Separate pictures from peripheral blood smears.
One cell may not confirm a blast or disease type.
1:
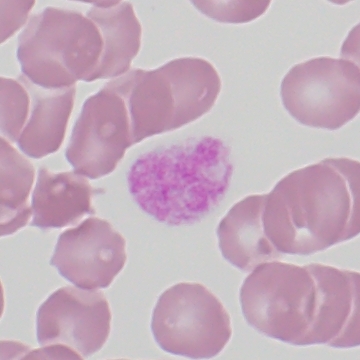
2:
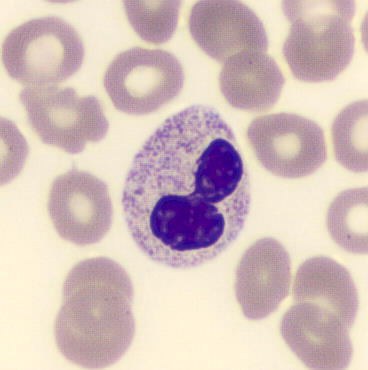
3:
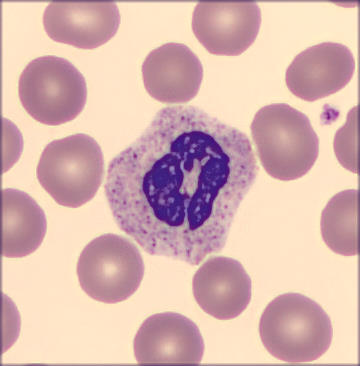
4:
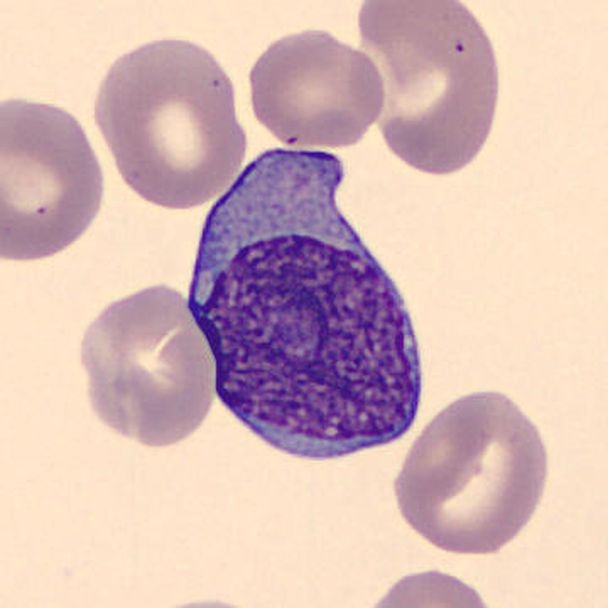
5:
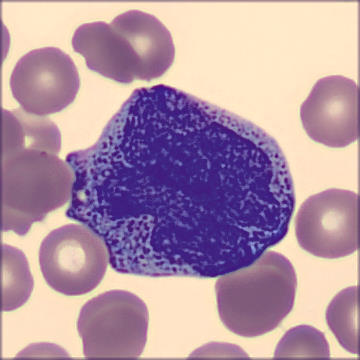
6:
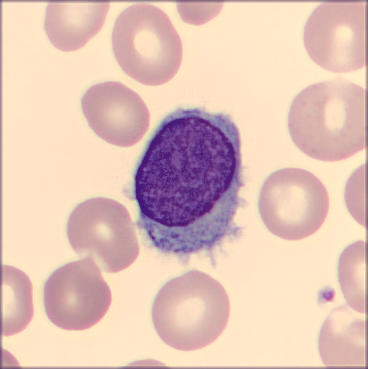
1: giant platelet
2: neutrophil
3: neutrophil
4: myeloblast
5: acute promyelocytic leukemia (AML-M3) cell
6: marginal zone lymphoma cell